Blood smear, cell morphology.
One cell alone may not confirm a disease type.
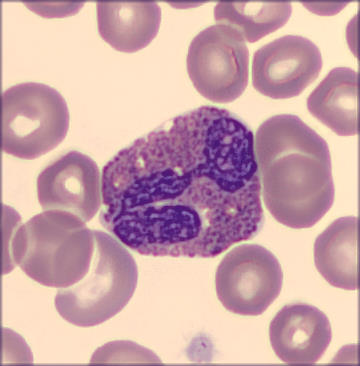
Eosinophil.